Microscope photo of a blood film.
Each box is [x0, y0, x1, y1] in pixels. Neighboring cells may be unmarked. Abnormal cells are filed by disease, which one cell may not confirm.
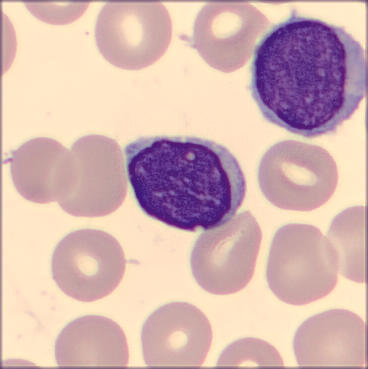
Chronic lymphocytic leukemia cell: [124, 133, 246, 231]
Chronic lymphocytic leukemia cell: [249, 14, 364, 138]